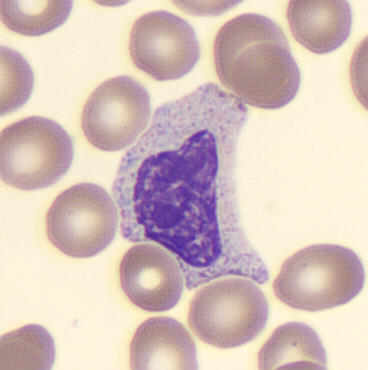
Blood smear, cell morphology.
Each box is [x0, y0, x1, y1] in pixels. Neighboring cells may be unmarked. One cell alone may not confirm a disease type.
Metamyelocyte: [111, 82, 267, 294]